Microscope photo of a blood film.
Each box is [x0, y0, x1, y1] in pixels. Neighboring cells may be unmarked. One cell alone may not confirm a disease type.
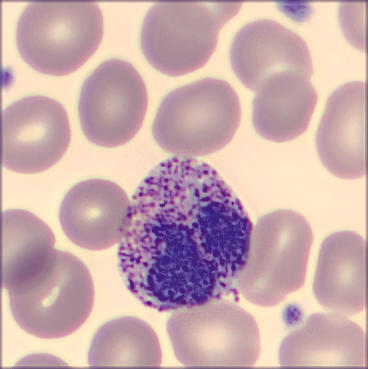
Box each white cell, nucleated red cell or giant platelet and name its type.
Basophil: [114, 154, 254, 314]